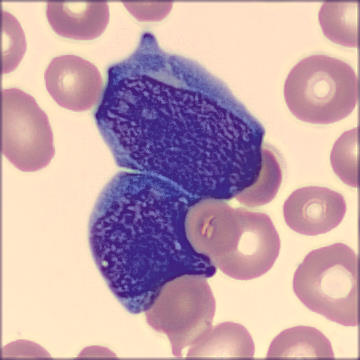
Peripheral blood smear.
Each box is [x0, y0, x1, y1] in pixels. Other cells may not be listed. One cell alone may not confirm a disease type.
[87, 170, 205, 317]: lymphoblast
[91, 37, 264, 202]: lymphoblast